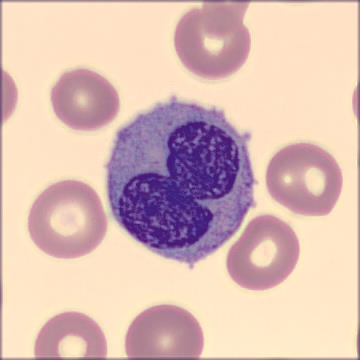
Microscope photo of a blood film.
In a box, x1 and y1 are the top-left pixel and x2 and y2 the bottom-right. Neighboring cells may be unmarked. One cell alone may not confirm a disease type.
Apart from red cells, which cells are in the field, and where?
Monocyte: x1=103 y1=97 x2=256 y2=266